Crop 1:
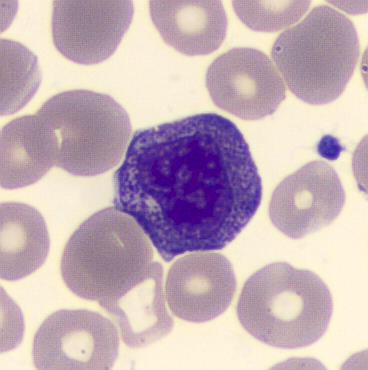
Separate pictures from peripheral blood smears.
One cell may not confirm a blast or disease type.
Promyelocyte.
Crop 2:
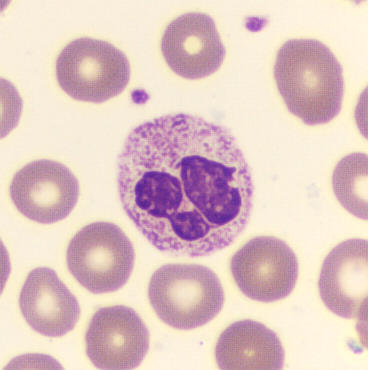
Neutrophil.
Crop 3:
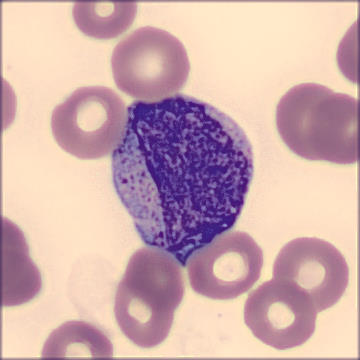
Acute promyelocytic leukemia (AML-M3) cell.
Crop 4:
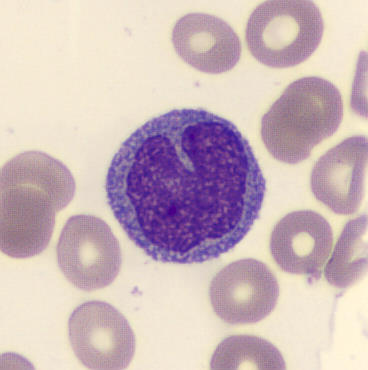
Monocyte.